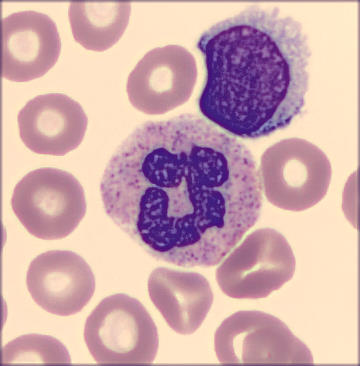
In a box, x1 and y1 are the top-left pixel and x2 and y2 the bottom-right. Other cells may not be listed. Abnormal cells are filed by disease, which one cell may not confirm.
Microscope photo of a blood film.
Neutrophil: x1=98 y1=115 x2=261 y2=269
Lymphocyte: x1=192 y1=2 x2=291 y2=170